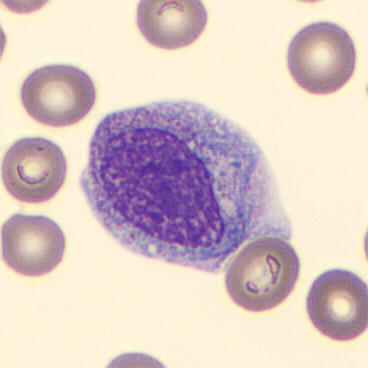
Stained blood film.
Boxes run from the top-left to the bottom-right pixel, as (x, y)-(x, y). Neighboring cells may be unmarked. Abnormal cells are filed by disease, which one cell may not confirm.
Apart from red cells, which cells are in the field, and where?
Promyelocyte: (76, 95)-(286, 276)